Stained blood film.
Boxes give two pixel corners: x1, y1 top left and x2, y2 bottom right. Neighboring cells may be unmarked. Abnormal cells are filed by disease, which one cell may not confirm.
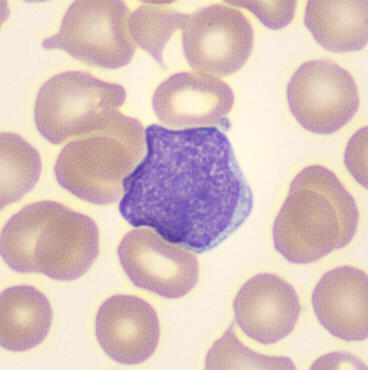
x1=118 y1=118 x2=257 y2=256: undifferentiated blast